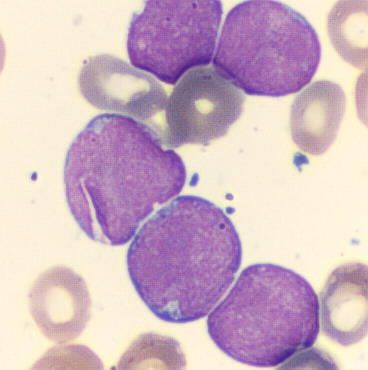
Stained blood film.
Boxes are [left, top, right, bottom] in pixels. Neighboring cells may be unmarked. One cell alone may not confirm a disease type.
5 cells are marked: lymphoblast (5).
Lymphoblast: [52, 120, 166, 231]
Lymphoblast: [120, 185, 247, 324]
Lymphoblast: [123, 0, 222, 84]
Lymphoblast: [202, 241, 321, 370]
Lymphoblast: [217, 0, 294, 85]